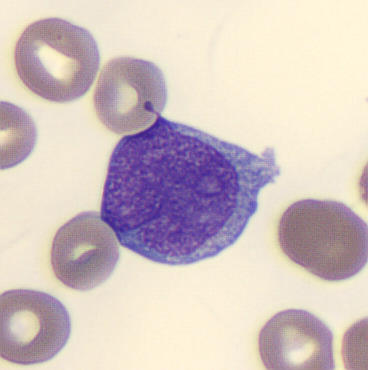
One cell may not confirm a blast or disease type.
Peripheral blood smear.
The cell is a myeloblast.